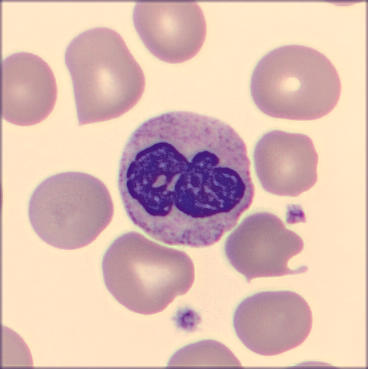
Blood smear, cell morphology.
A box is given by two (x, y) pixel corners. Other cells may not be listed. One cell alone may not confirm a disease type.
(116, 107)-(254, 249): neutrophil